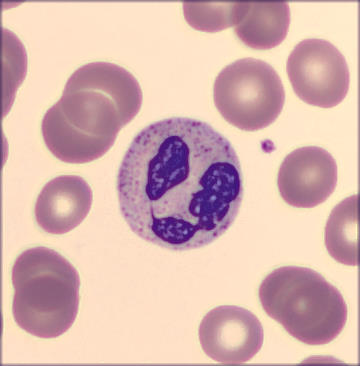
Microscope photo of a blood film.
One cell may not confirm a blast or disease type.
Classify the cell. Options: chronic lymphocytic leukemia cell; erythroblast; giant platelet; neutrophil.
This is a neutrophil.